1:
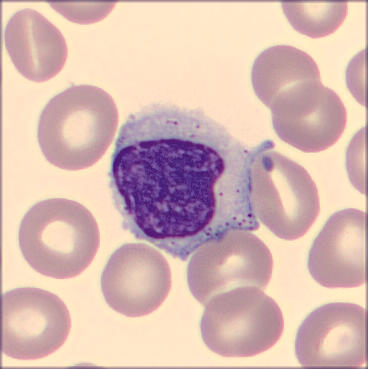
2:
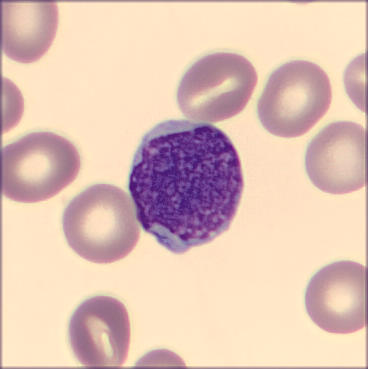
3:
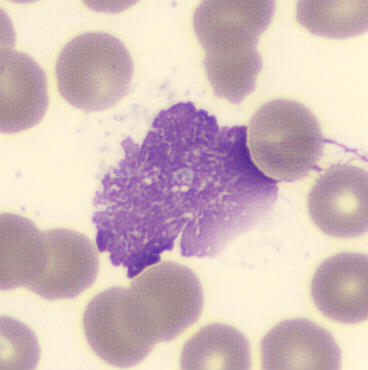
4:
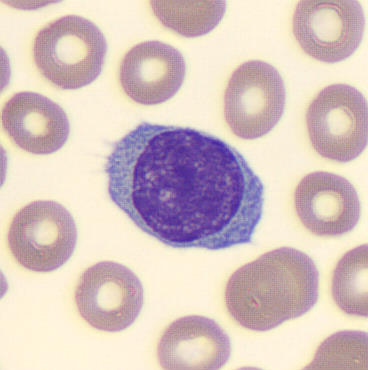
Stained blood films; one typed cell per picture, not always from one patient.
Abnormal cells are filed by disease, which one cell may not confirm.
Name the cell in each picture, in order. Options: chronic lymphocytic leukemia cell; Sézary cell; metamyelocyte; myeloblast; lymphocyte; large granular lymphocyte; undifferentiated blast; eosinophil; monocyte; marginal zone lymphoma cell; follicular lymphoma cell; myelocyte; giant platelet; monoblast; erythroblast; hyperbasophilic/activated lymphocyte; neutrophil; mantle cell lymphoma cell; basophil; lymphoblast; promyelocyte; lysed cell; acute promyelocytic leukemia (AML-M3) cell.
1: large granular lymphocyte
2: lymphoblast
3: lysed cell
4: chronic lymphocytic leukemia cell